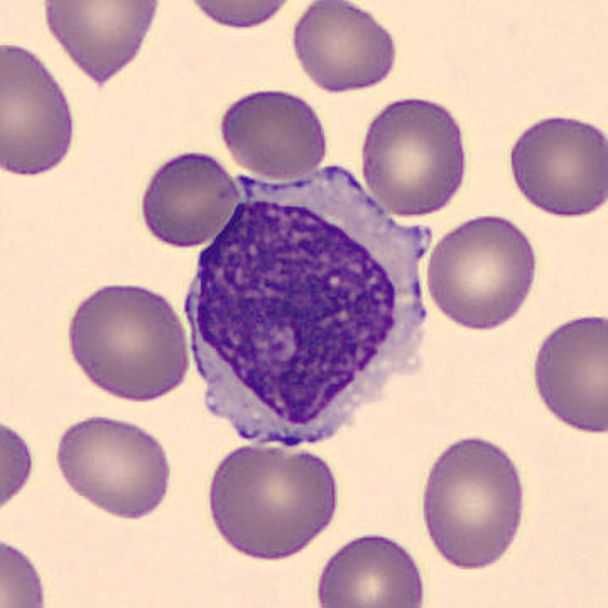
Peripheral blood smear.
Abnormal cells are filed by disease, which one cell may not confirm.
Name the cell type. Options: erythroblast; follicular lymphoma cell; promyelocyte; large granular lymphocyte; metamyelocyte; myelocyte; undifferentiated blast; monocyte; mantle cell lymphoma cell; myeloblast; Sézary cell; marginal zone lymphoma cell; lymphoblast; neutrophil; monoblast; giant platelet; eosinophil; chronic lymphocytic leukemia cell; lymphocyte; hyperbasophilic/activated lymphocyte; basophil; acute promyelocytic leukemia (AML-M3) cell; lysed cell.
This is a marginal zone lymphoma cell.